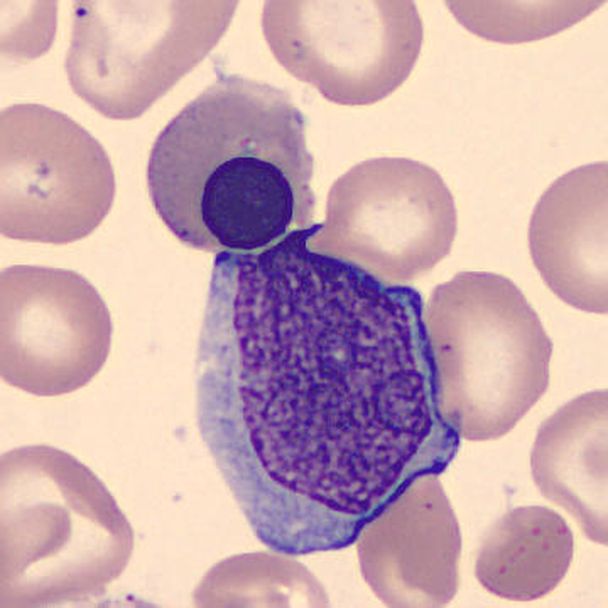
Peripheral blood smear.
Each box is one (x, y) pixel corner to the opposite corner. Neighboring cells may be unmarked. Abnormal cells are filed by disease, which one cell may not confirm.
Erythroblast: (108, 80) to (336, 240)
Myeloblast: (190, 223) to (461, 559)